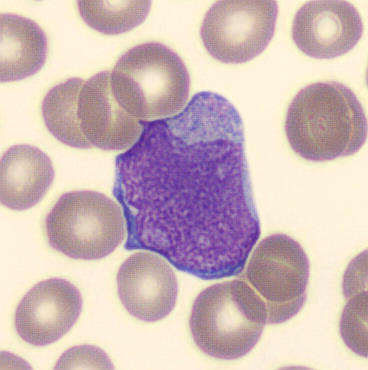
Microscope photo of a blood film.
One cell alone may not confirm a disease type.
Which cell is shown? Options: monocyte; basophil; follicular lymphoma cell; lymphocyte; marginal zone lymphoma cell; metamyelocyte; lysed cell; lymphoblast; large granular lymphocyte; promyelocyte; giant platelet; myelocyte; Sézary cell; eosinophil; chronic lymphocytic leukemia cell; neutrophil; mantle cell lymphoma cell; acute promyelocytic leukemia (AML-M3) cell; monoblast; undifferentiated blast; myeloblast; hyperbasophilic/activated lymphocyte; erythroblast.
Myeloblast.